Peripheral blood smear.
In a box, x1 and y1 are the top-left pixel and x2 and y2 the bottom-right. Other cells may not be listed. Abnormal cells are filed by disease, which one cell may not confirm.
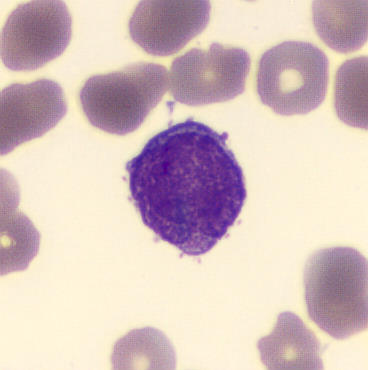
Acute promyelocytic leukemia (AML-M3) cell: x1=124 y1=118 x2=249 y2=259